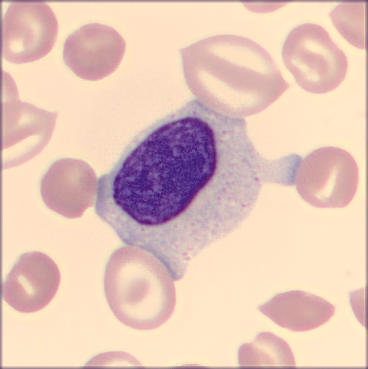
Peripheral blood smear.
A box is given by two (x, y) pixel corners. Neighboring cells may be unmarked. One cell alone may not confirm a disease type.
Large granular lymphocyte: (94, 98)-(262, 280)